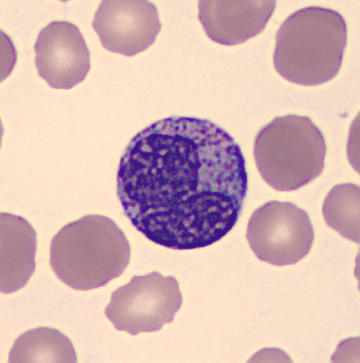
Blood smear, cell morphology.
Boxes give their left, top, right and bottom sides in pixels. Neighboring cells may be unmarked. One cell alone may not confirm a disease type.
Metamyelocyte: left=111, top=104, right=248, bottom=245